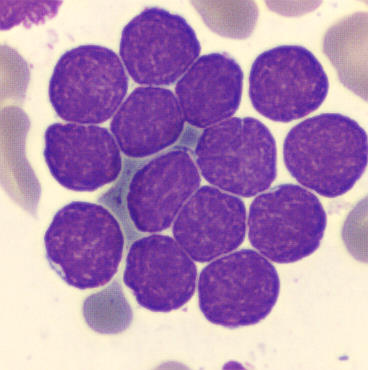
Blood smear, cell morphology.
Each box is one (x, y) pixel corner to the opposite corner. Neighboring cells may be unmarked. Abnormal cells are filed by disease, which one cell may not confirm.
Follicular lymphoma cell: (20, 199) to (127, 286)
Follicular lymphoma cell: (27, 111) to (114, 184)
Follicular lymphoma cell: (118, 5) to (198, 86)
Follicular lymphoma cell: (123, 232) to (197, 313)
Follicular lymphoma cell: (126, 149) to (198, 233)
Follicular lymphoma cell: (194, 247) to (283, 330)
Follicular lymphoma cell: (195, 117) to (278, 196)
Follicular lymphoma cell: (280, 110) to (367, 197)
8 cells are marked: follicular lymphoma cell (8).